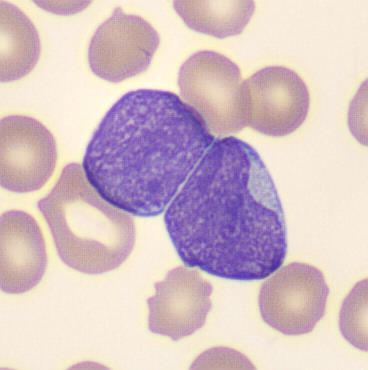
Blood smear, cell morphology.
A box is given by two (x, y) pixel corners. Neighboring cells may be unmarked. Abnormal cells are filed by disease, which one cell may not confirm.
(81, 87)-(213, 218): undifferentiated blast
(164, 135)-(290, 284): undifferentiated blast